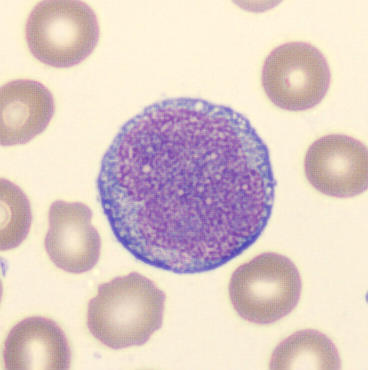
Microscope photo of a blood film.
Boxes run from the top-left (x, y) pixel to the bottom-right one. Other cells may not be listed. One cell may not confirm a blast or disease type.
Monoblast: (93, 91) to (279, 278)